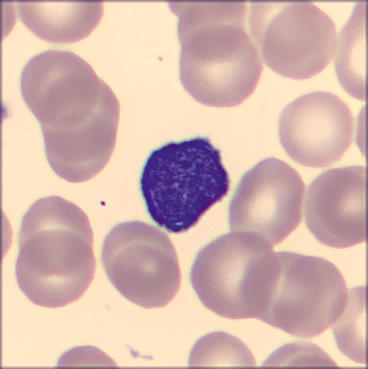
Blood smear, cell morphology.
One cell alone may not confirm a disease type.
Cell type: lymphocyte.